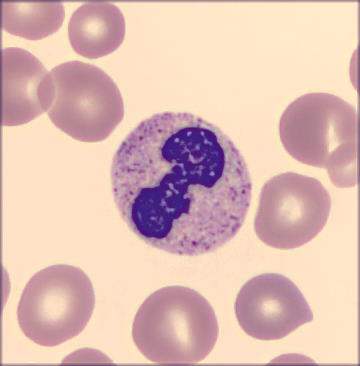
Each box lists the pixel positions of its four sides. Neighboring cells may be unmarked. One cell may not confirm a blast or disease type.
Peripheral blood smear.
left=109, top=109, right=252, bottom=259: neutrophil